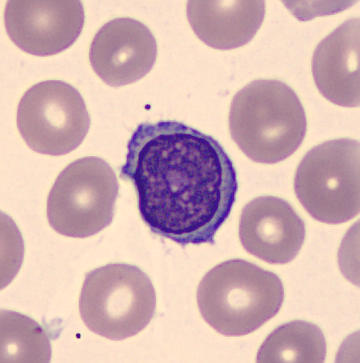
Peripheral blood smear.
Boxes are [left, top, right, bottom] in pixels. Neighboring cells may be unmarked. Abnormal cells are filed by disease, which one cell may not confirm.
Chronic lymphocytic leukemia cell: [123, 118, 238, 248]